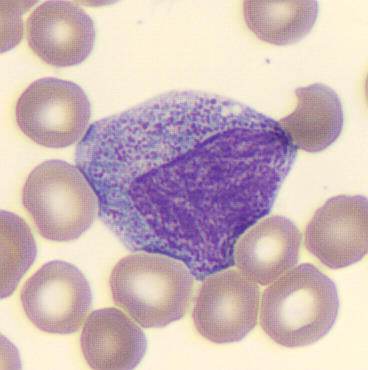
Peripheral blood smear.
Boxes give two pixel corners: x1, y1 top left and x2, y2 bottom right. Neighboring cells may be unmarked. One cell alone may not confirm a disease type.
x1=78 y1=83 x2=296 y2=283: promyelocyte